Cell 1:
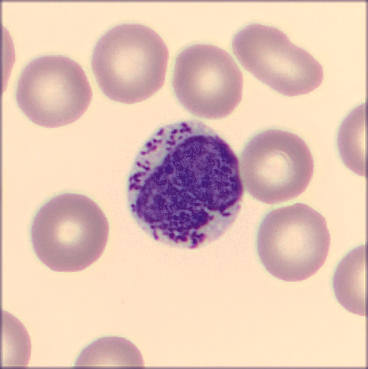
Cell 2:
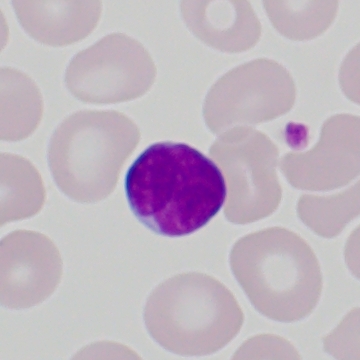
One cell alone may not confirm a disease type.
Stained blood films; one typed cell per picture, not always from one patient.
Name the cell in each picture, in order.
Cell 1: basophil
Cell 2: follicular lymphoma cell